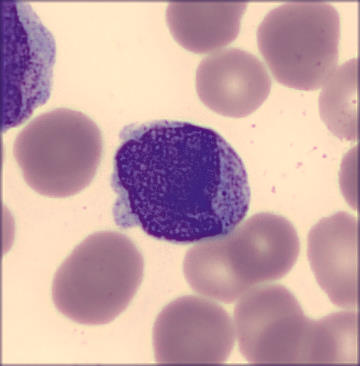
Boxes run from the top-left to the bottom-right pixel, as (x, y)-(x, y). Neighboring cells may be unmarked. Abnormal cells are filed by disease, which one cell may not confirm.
Peripheral blood smear.
Acute promyelocytic leukemia (AML-M3) cell: (108, 117)-(250, 244)